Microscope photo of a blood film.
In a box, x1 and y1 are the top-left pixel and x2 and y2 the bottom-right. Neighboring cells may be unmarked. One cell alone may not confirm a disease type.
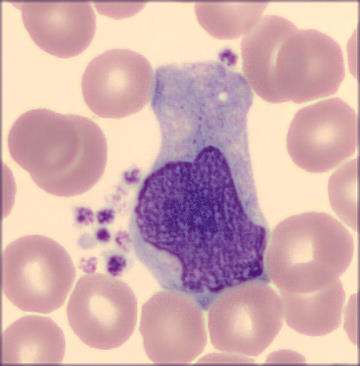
x1=130 y1=58 x2=268 y2=310: hyperbasophilic/activated lymphocyte